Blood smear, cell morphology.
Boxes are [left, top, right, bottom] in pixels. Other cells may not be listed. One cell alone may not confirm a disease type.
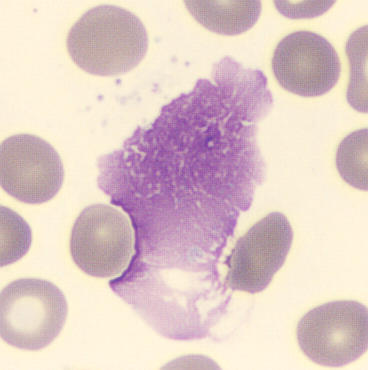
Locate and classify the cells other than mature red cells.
Lysed cell: [96, 66, 269, 268]